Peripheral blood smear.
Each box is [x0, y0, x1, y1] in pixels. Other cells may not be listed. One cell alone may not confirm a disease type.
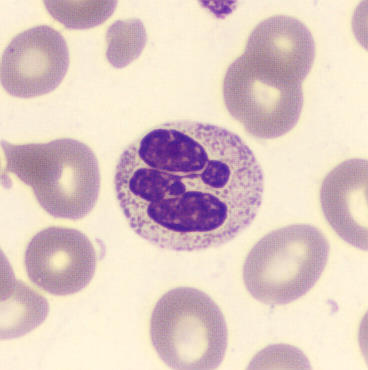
Neutrophil: [111, 117, 266, 255]